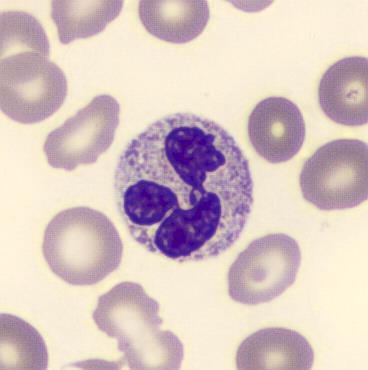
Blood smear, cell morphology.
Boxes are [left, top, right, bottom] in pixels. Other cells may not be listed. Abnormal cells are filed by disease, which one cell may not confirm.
Neutrophil: [112, 109, 258, 264]